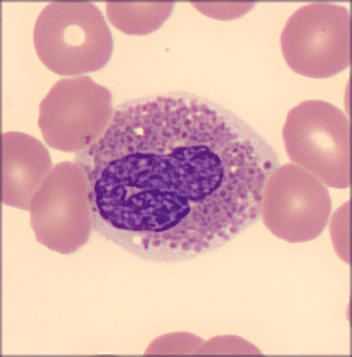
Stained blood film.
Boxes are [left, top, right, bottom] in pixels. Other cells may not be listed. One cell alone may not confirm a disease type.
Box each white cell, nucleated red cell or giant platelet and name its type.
Eosinophil: [86, 86, 270, 266]